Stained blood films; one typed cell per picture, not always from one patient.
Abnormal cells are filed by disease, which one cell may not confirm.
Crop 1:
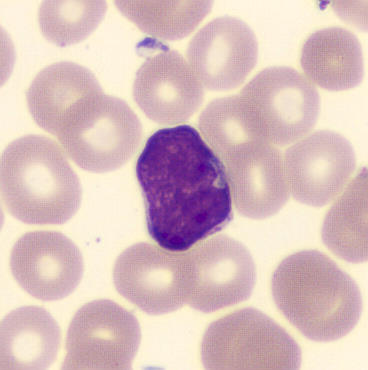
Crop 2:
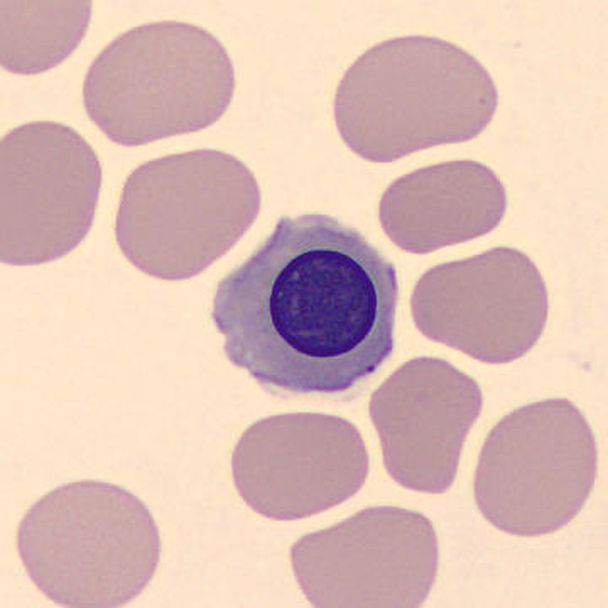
Crop 1: follicular lymphoma cell
Crop 2: erythroblast